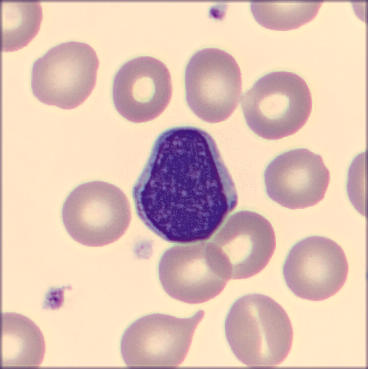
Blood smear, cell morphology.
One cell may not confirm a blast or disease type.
Classified as a chronic lymphocytic leukemia cell.